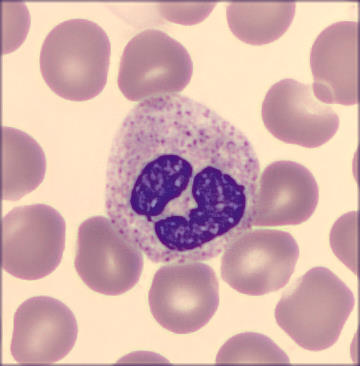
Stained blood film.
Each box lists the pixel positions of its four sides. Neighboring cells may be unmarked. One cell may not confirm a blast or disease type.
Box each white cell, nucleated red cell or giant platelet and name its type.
Neutrophil: left=101, top=91, right=260, bottom=265